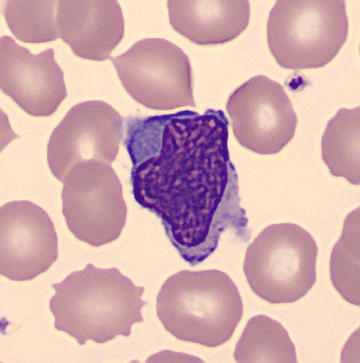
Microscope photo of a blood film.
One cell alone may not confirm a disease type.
Cell type: hyperbasophilic/activated lymphocyte.